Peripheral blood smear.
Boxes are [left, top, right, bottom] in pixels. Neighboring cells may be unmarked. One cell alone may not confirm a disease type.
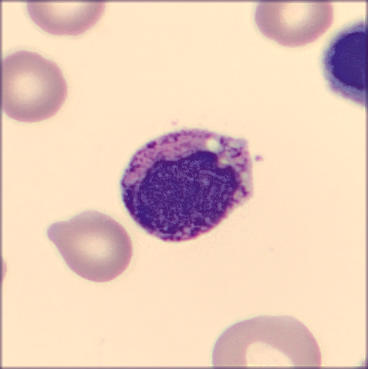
Basophil: [119, 124, 254, 243]